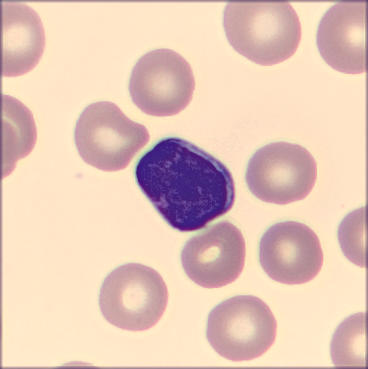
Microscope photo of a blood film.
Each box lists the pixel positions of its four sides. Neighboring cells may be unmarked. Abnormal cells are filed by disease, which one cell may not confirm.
left=133, top=134, right=235, bottom=232: chronic lymphocytic leukemia cell